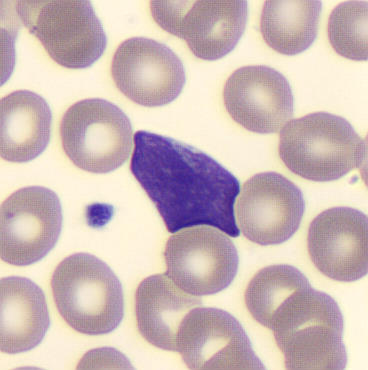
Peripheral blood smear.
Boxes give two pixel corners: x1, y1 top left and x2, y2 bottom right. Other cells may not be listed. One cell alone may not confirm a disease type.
x1=128 y1=124 x2=243 y2=239: follicular lymphoma cell